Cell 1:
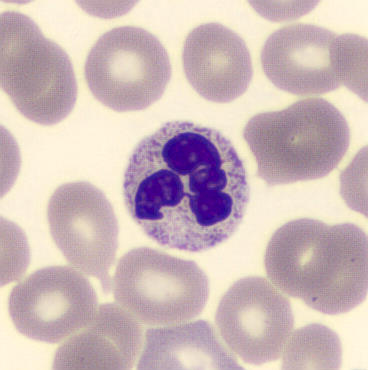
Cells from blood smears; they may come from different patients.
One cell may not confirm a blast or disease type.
Neutrophil.
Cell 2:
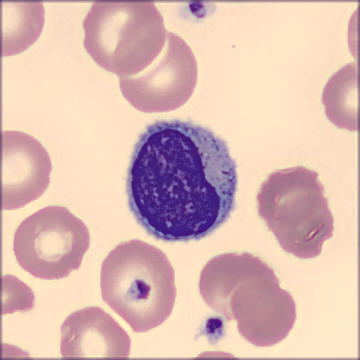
Large granular lymphocyte.
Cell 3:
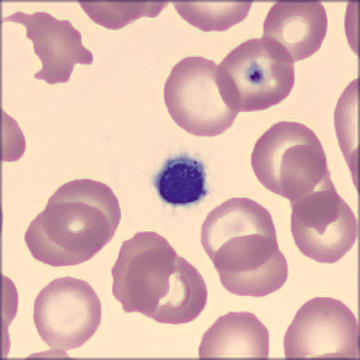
Giant platelet.